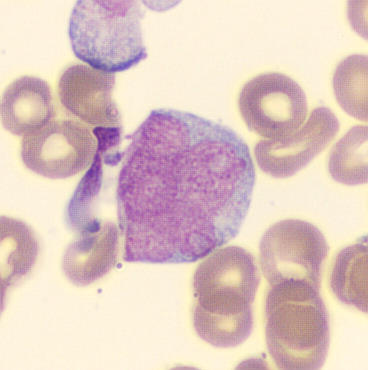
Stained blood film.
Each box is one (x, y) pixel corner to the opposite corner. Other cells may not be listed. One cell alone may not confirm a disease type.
(113, 103) to (258, 263): acute promyelocytic leukemia (AML-M3) cell